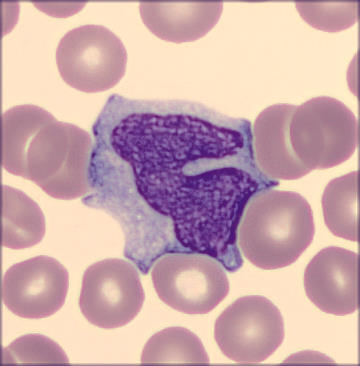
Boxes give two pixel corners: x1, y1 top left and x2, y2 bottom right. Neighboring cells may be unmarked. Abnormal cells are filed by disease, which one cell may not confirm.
Microscope photo of a blood film.
x1=84 y1=93 x2=261 y2=278: monocyte